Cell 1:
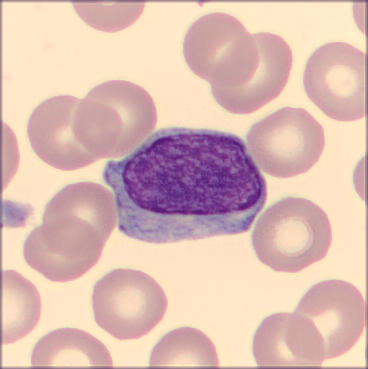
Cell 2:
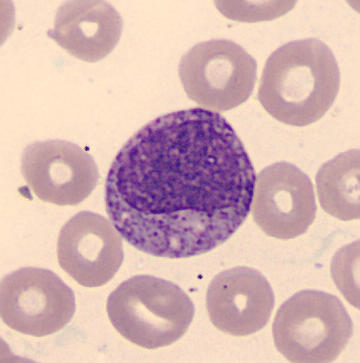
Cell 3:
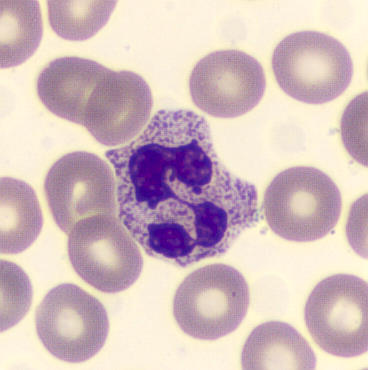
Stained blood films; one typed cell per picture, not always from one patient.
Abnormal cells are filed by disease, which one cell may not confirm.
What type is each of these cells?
Cell 1: hyperbasophilic/activated lymphocyte
Cell 2: myelocyte
Cell 3: neutrophil